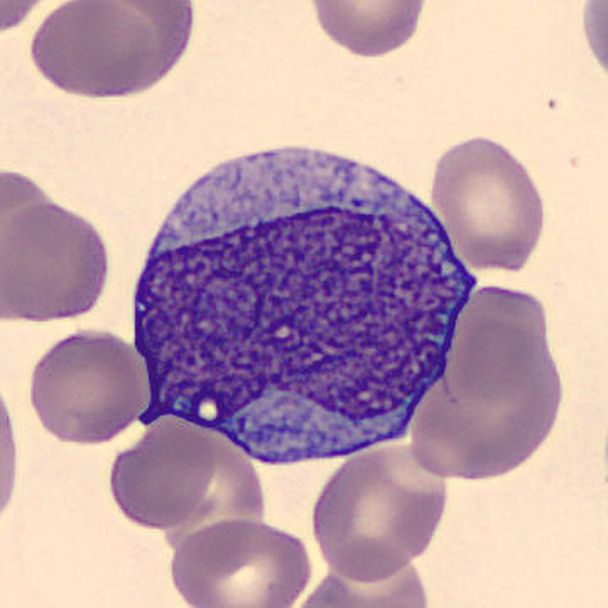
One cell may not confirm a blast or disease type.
Blood smear, cell morphology.
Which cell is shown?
Myeloblast.